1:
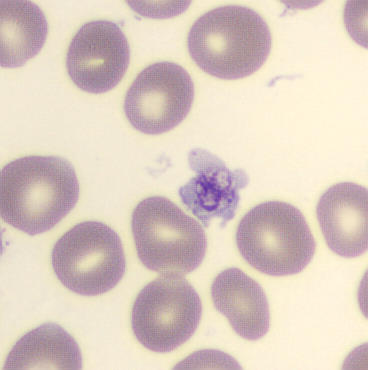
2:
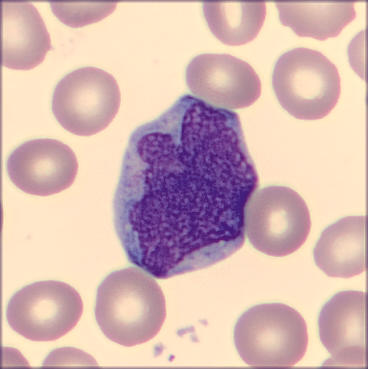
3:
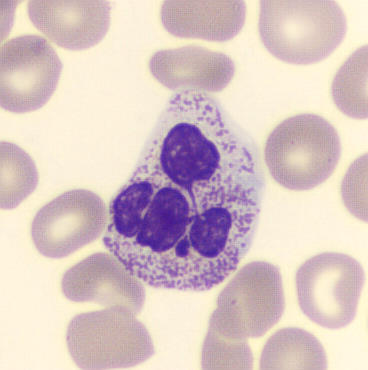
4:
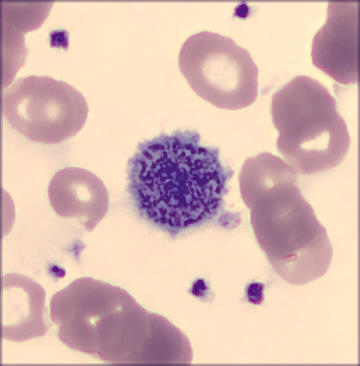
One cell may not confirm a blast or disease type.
Stained blood films; one typed cell per picture, not always from one patient.
1: giant platelet
2: lymphoblast
3: neutrophil
4: giant platelet